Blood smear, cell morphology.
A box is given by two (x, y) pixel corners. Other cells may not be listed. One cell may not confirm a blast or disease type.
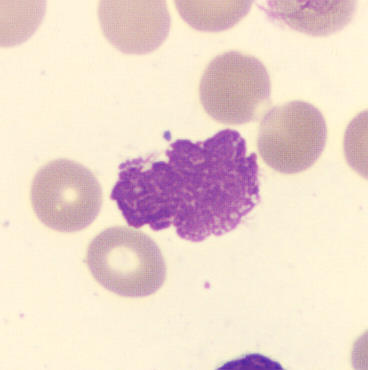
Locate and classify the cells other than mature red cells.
Lysed cell: (111, 126)-(264, 243)